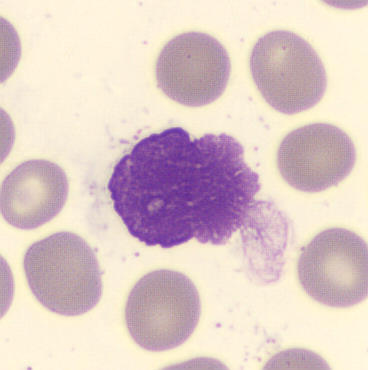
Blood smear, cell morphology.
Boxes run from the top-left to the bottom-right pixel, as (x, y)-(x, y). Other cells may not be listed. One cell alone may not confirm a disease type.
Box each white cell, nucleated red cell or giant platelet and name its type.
Lysed cell: (106, 124)-(260, 250)